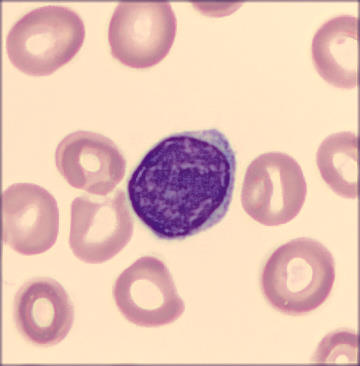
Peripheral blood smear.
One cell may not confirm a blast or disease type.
Cell type: chronic lymphocytic leukemia cell.